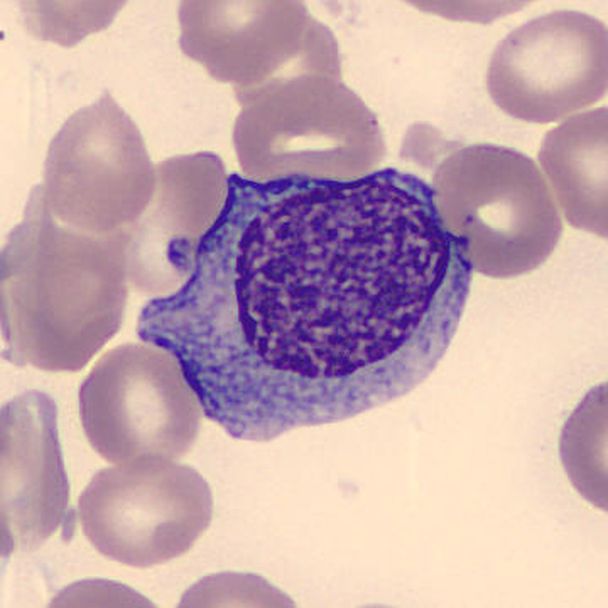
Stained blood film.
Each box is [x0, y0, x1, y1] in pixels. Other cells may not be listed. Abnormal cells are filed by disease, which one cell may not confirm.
Hyperbasophilic/activated lymphocyte: [138, 158, 478, 443]